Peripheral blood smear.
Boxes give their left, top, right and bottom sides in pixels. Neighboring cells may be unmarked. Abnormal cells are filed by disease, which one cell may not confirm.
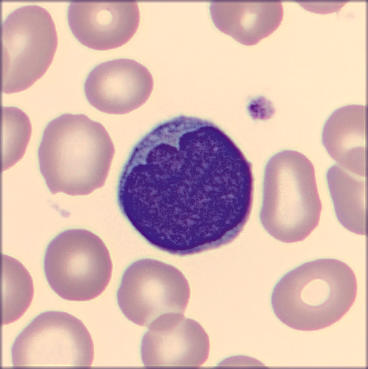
Sézary cell: left=114, top=113, right=255, bottom=258